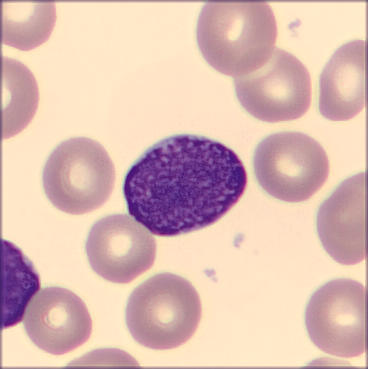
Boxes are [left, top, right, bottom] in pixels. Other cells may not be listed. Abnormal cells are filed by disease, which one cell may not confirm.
Microscope photo of a blood film.
[121, 132, 247, 238]: lymphoblast